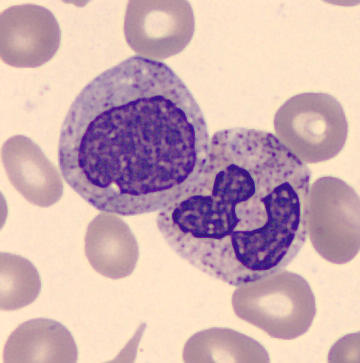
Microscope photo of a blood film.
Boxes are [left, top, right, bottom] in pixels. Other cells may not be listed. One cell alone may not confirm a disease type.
Myelocyte: [56, 55, 211, 216]